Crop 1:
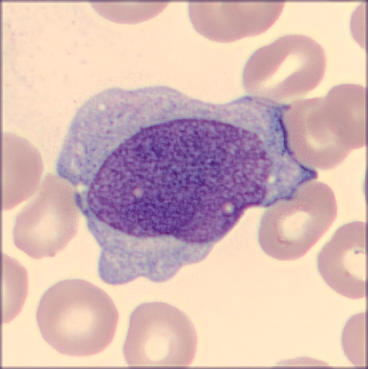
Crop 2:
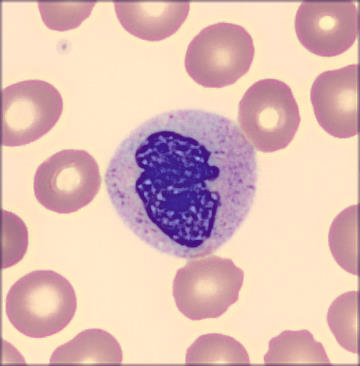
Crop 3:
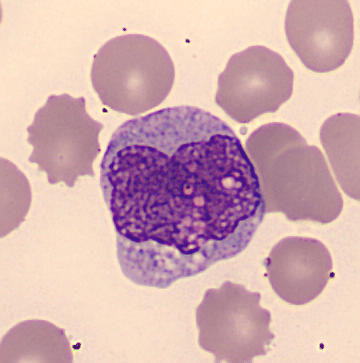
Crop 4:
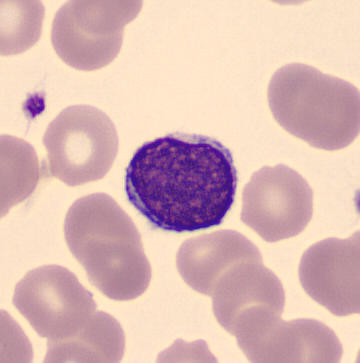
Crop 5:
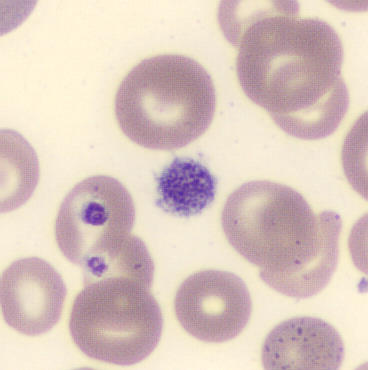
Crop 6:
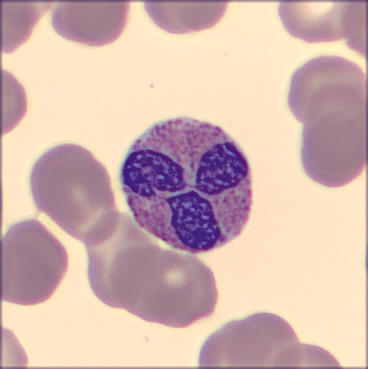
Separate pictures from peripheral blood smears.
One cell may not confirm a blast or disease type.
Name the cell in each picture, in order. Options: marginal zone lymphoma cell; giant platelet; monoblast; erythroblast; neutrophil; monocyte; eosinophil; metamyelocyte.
Crop 1: monoblast
Crop 2: neutrophil
Crop 3: monoblast
Crop 4: marginal zone lymphoma cell
Crop 5: giant platelet
Crop 6: eosinophil